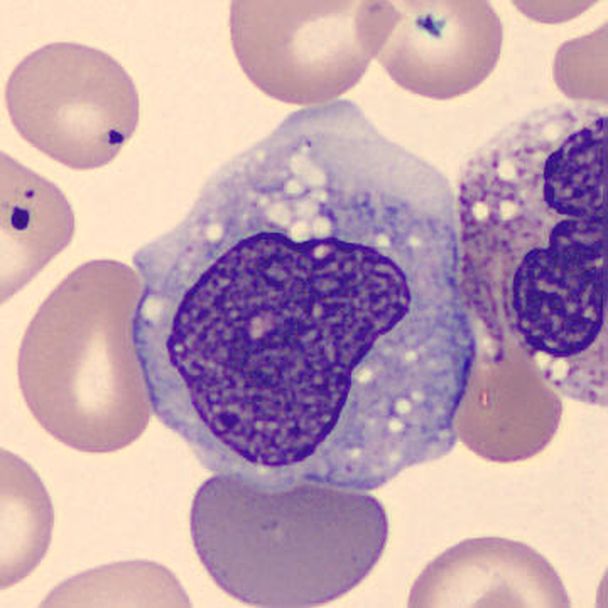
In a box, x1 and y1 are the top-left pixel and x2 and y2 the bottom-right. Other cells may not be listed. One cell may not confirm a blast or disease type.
Microscope photo of a blood film.
Monocyte: x1=136 y1=102 x2=492 y2=498